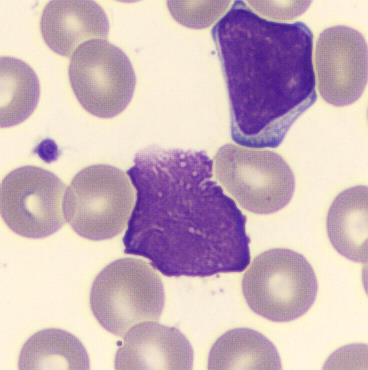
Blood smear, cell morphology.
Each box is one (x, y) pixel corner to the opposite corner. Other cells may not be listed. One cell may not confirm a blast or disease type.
Lysed cell: (121, 143) to (251, 280)
Chronic lymphocytic leukemia cell: (190, 0) to (316, 155)